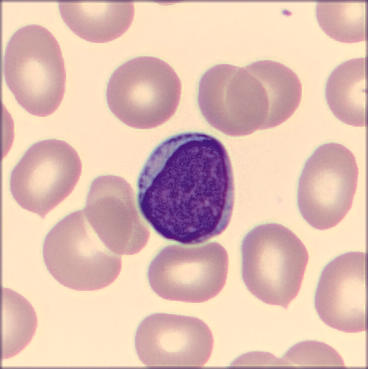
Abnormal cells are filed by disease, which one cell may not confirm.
Microscope photo of a blood film.
This is a lymphocyte.